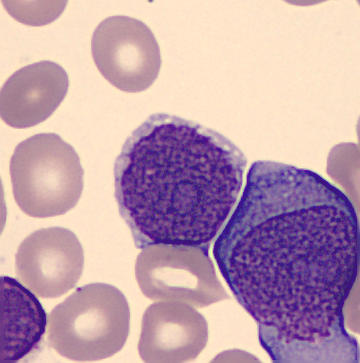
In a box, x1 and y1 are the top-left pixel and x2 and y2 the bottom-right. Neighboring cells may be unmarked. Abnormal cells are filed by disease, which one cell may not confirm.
Peripheral blood smear.
Myeloblast: x1=112 y1=109 x2=245 y2=253
Myeloblast: x1=209 y1=157 x2=357 y2=361